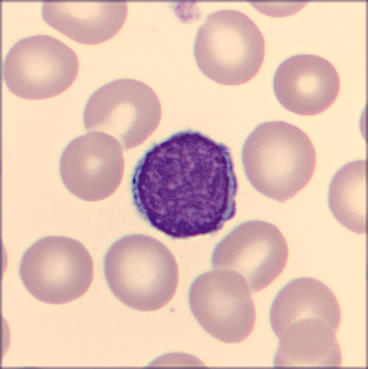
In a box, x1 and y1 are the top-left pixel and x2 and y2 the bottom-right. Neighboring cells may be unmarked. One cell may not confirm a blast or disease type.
Peripheral blood smear.
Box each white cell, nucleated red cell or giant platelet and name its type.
Marginal zone lymphoma cell: x1=128 y1=128 x2=240 y2=240